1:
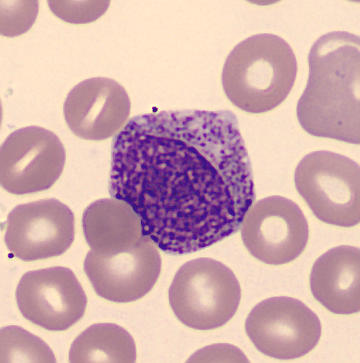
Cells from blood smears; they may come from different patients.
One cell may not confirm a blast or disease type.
Myelocyte.
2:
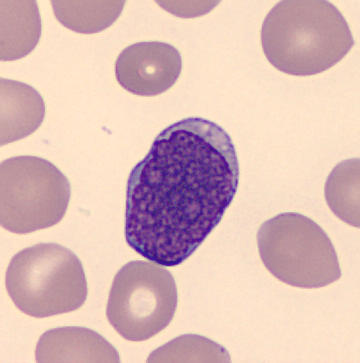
Undifferentiated blast.